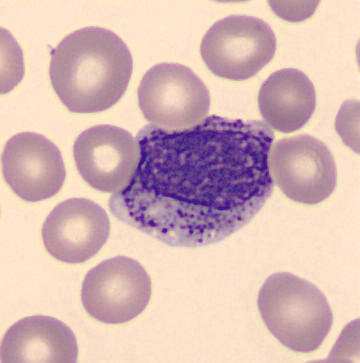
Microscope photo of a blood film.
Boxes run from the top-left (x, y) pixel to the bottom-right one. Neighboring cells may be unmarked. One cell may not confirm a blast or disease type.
(111, 112) to (275, 251): myelocyte